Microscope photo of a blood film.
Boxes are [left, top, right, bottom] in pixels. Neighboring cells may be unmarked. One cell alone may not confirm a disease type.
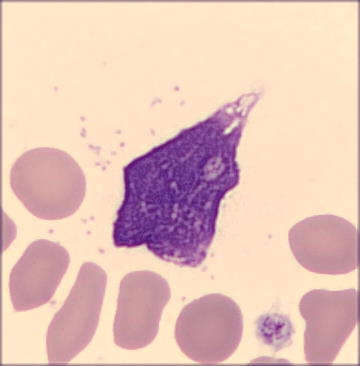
[112, 114, 243, 269]: lysed cell